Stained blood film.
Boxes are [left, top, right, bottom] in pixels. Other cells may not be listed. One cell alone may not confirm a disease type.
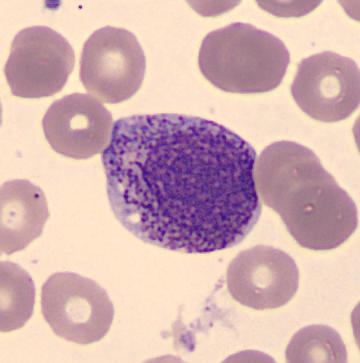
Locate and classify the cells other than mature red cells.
Promyelocyte: [99, 111, 261, 255]